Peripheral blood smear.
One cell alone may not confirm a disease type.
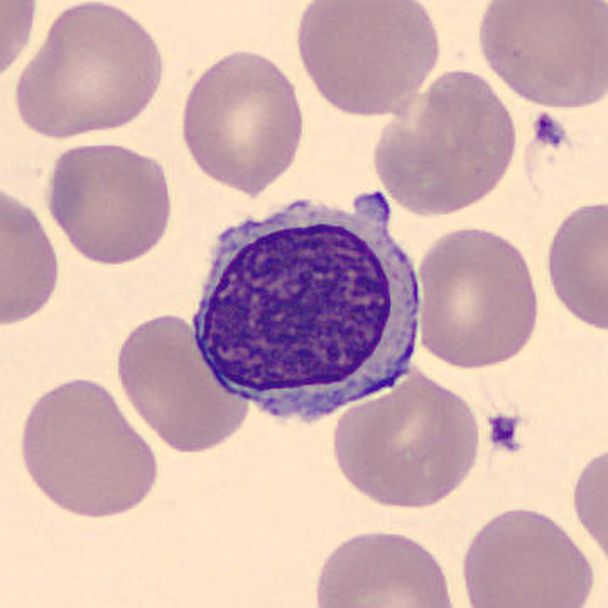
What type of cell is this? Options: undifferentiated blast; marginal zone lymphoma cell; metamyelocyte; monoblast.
Marginal zone lymphoma cell.